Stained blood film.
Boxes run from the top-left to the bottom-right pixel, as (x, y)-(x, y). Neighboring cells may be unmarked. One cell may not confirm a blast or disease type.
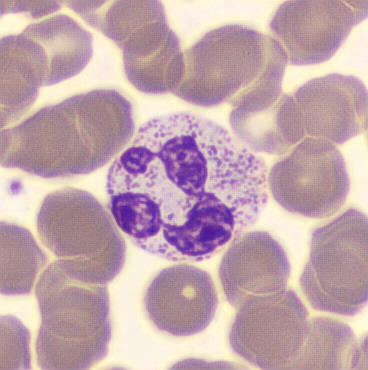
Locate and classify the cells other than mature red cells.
Neutrophil: (104, 109)-(268, 264)